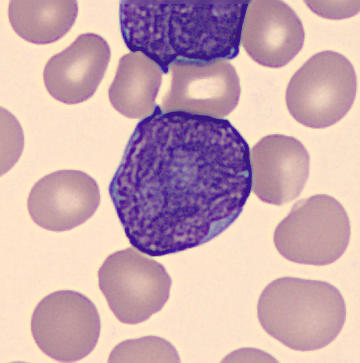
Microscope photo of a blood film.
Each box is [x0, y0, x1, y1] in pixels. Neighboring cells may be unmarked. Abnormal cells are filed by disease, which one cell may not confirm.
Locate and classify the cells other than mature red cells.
Lymphoblast: [107, 102, 252, 257]
Lymphoblast: [111, 0, 241, 84]